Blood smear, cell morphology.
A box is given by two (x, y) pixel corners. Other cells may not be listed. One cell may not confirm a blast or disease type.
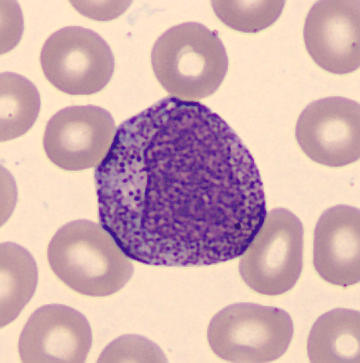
Promyelocyte: (93, 95)-(266, 269)